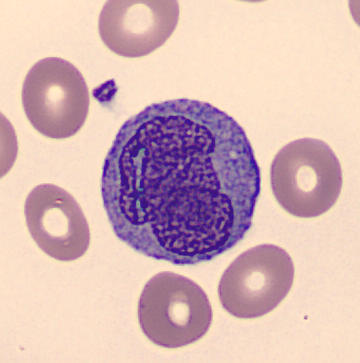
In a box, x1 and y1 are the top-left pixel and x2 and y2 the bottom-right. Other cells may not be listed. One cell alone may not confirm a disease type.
Microscope photo of a blood film.
x1=99 y1=97 x2=262 y2=266: monoblast